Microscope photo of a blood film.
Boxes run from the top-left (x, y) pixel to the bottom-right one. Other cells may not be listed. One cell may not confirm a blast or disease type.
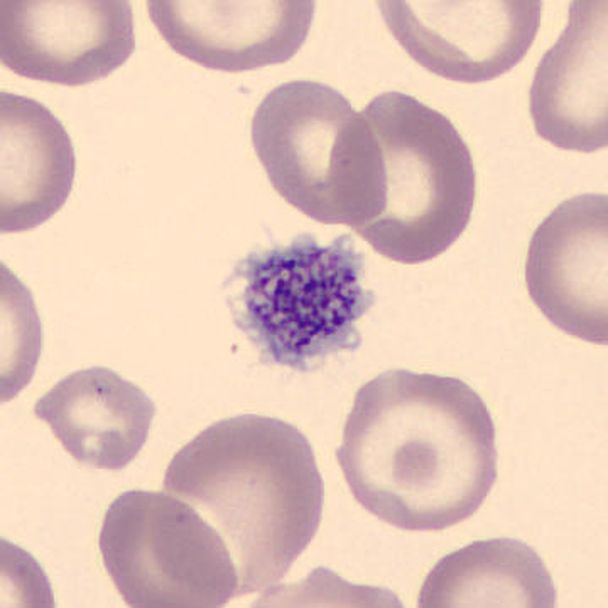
(221, 232) to (374, 374): giant platelet